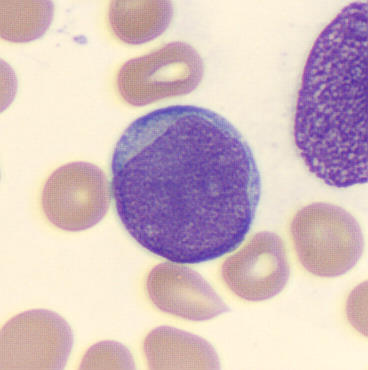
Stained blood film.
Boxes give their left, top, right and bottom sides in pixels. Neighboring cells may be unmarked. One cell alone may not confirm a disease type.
Myeloblast: left=107, top=101, right=266, bottom=265